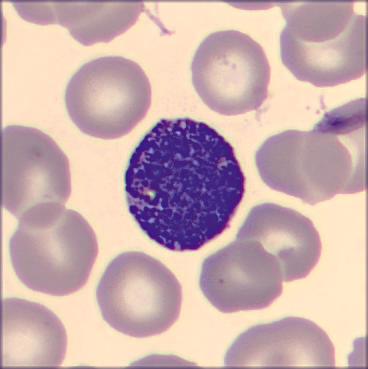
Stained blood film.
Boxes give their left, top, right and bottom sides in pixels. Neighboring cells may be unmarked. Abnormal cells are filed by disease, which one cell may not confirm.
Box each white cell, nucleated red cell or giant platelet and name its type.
Basophil: left=124, top=114, right=245, bottom=253